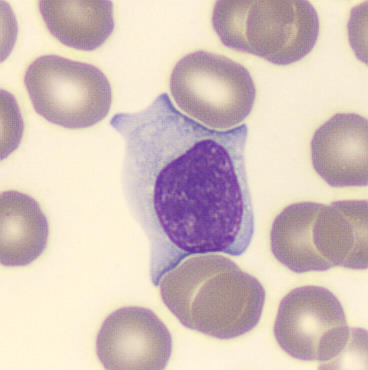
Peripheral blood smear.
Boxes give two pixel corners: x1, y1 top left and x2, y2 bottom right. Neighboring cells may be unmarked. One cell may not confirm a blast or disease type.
x1=108 y1=89 x2=256 y2=289: hyperbasophilic/activated lymphocyte